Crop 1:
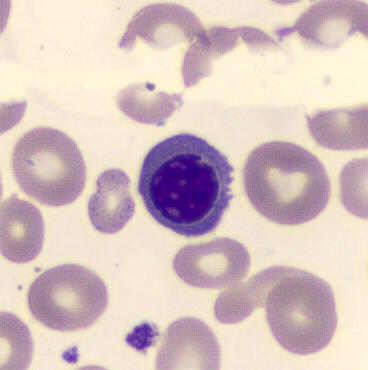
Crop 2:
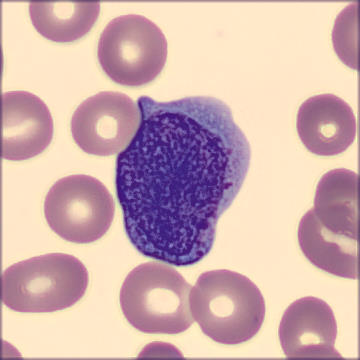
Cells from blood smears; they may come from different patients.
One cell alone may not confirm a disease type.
Crop 1: erythroblast
Crop 2: acute promyelocytic leukemia (AML-M3) cell